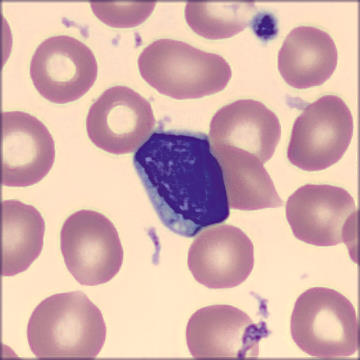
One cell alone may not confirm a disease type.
Peripheral blood smear.
This is a chronic lymphocytic leukemia cell.